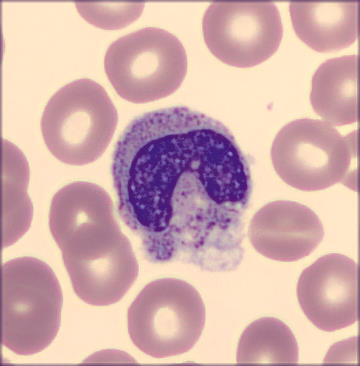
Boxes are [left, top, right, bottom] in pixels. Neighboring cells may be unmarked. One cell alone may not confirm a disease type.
Blood smear, cell morphology.
[109, 104, 253, 273]: metamyelocyte